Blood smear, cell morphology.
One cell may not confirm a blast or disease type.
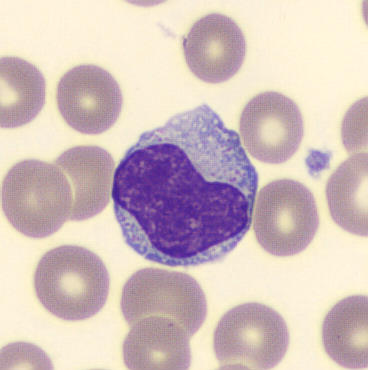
The cell is a hyperbasophilic/activated lymphocyte.